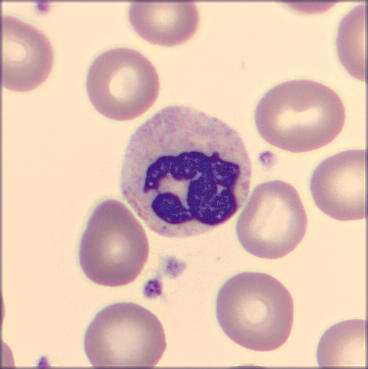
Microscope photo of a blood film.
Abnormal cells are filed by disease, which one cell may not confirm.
The cell is a neutrophil.